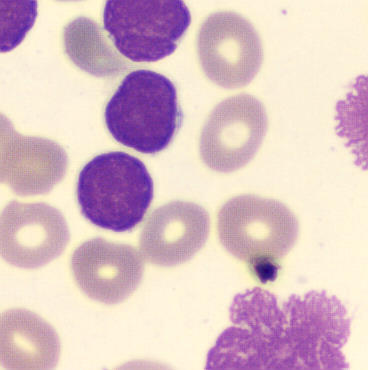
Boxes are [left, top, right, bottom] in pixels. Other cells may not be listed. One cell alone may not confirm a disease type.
Stained blood film.
Follicular lymphoma cell: [74, 150, 153, 231]
Follicular lymphoma cell: [102, 66, 184, 155]
Lysed cell: [178, 265, 350, 370]
3 cells are marked: follicular lymphoma cell (2) and lysed cell (1).